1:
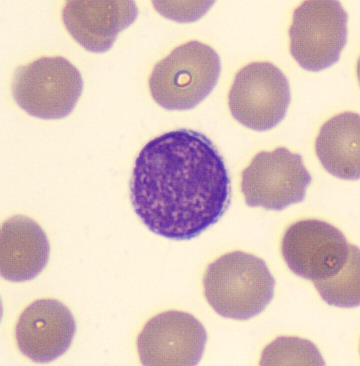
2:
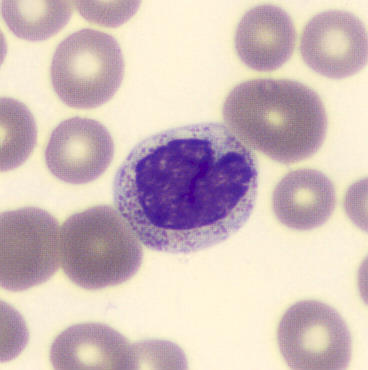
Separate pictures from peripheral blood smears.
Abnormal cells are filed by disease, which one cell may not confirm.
1: lymphocyte
2: metamyelocyte